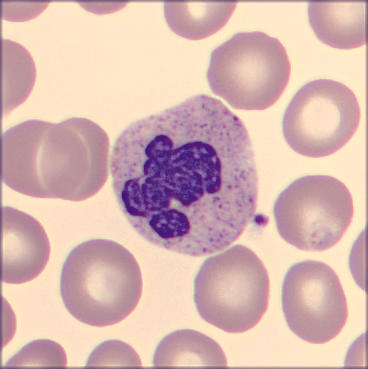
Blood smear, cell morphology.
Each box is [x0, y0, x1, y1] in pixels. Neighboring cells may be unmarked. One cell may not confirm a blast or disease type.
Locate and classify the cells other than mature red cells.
Neutrophil: [109, 93, 260, 259]